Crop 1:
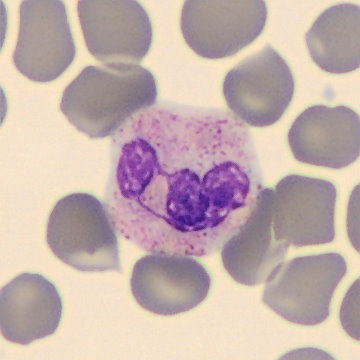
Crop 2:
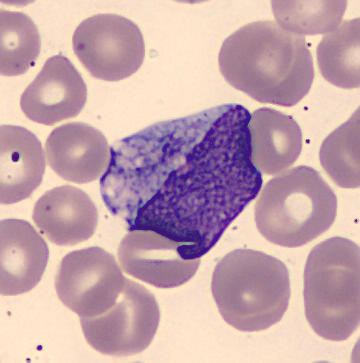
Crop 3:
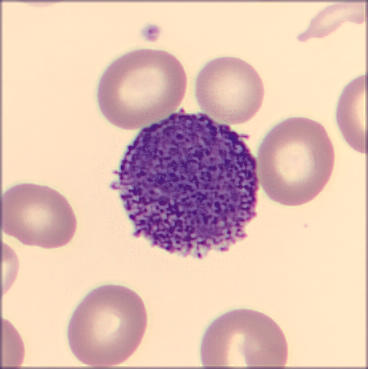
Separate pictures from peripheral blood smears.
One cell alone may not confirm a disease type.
Crop 1: neutrophil
Crop 2: myeloblast
Crop 3: basophil